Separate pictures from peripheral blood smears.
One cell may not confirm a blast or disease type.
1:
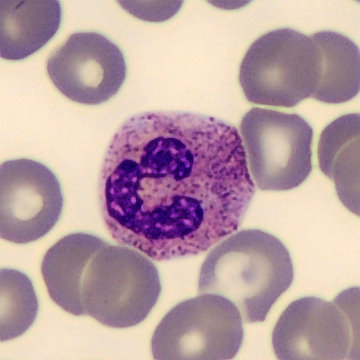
Neutrophil.
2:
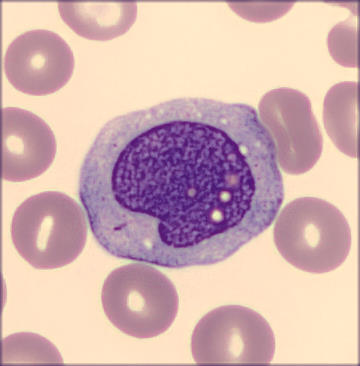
Monocyte.
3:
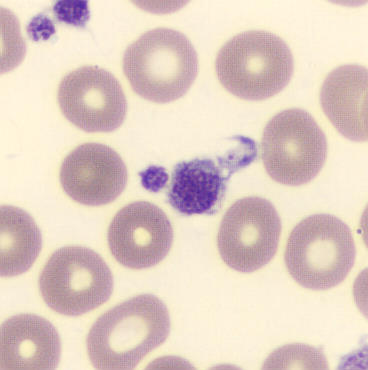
Giant platelet.
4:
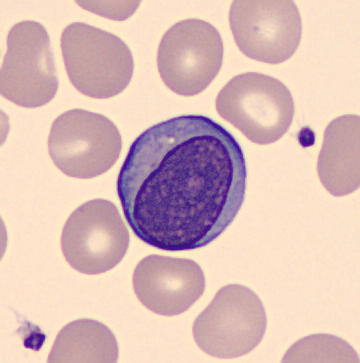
Hyperbasophilic/activated lymphocyte.
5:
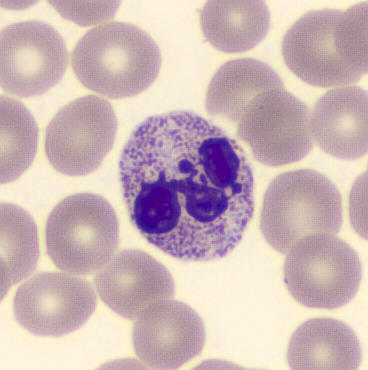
Neutrophil.
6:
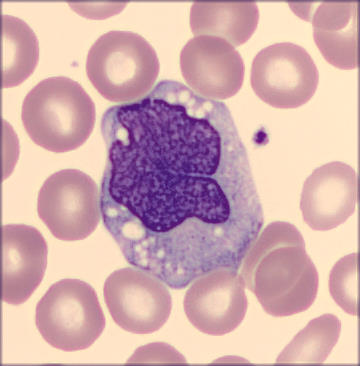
Monocyte.